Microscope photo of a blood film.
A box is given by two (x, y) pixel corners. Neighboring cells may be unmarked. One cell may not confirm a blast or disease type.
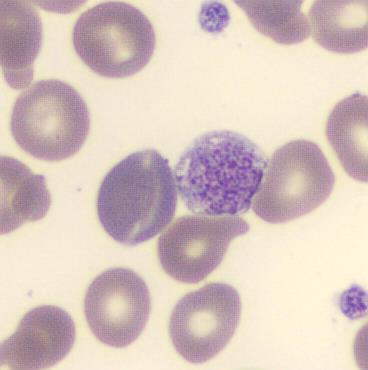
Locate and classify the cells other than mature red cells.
Giant platelet: (170, 127)-(267, 217)